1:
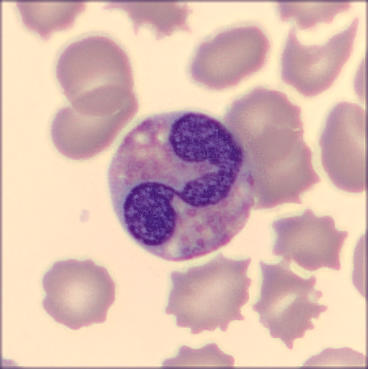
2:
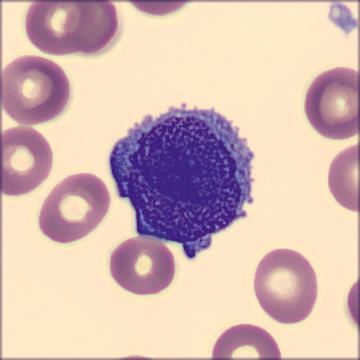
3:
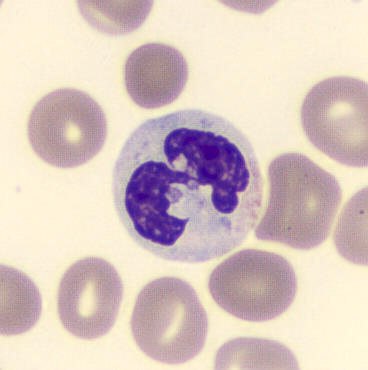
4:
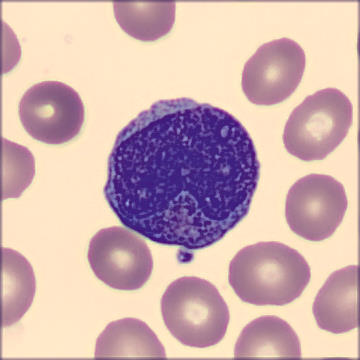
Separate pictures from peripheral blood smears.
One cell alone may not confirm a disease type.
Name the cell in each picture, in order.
1: eosinophil
2: acute promyelocytic leukemia (AML-M3) cell
3: neutrophil
4: acute promyelocytic leukemia (AML-M3) cell